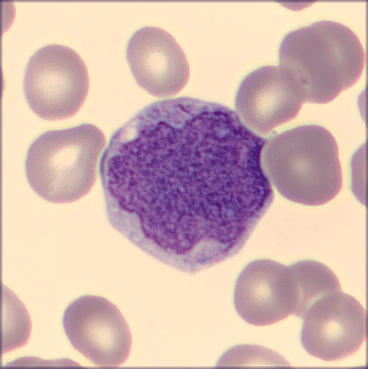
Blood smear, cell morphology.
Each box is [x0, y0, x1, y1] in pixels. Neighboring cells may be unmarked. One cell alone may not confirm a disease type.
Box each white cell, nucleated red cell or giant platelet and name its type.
Acute promyelocytic leukemia (AML-M3) cell: [96, 95, 275, 275]